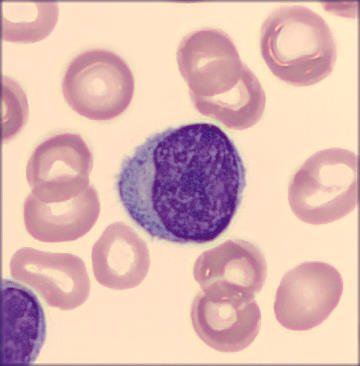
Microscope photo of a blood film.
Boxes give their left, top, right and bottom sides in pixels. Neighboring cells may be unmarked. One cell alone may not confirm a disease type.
Chronic lymphocytic leukemia cell: left=115, top=121, right=249, bottom=247